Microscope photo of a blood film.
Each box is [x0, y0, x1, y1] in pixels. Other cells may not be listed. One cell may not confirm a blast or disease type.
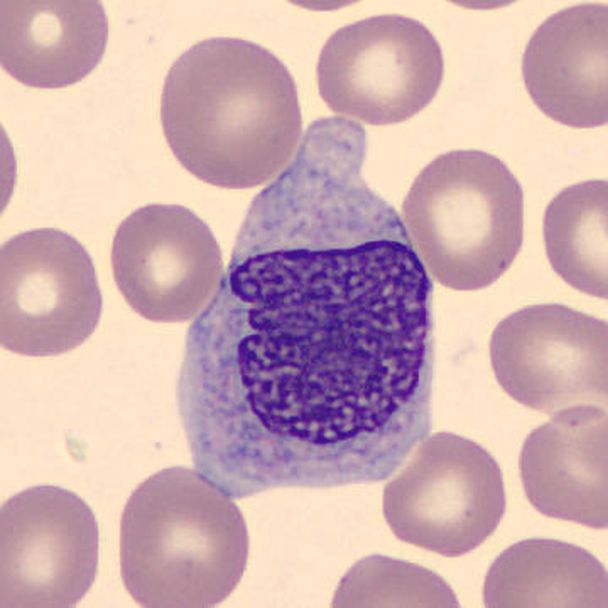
Monocyte: [180, 122, 441, 501]